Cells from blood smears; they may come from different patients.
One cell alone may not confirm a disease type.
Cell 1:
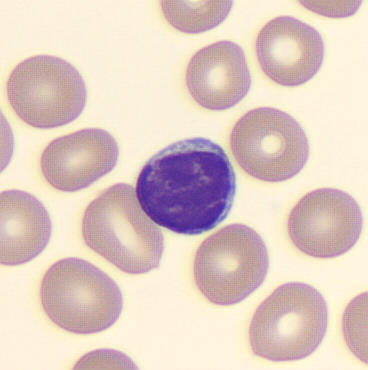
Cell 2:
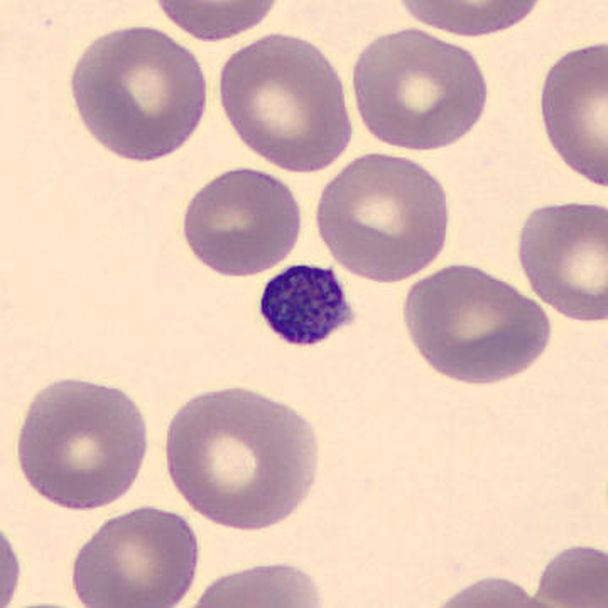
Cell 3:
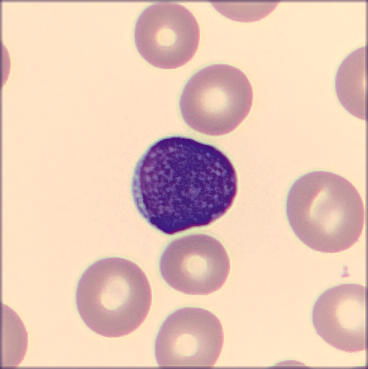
Cell 1: chronic lymphocytic leukemia cell
Cell 2: giant platelet
Cell 3: lymphoblast